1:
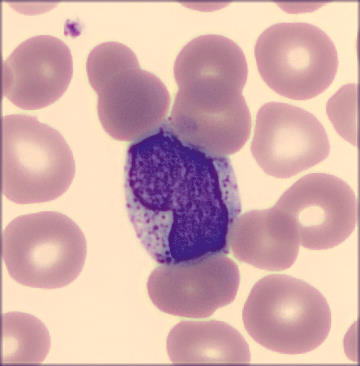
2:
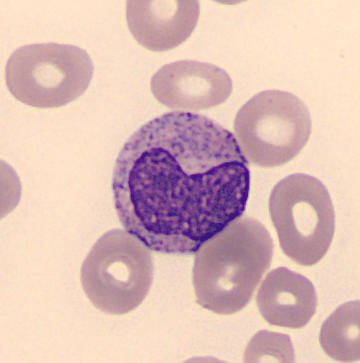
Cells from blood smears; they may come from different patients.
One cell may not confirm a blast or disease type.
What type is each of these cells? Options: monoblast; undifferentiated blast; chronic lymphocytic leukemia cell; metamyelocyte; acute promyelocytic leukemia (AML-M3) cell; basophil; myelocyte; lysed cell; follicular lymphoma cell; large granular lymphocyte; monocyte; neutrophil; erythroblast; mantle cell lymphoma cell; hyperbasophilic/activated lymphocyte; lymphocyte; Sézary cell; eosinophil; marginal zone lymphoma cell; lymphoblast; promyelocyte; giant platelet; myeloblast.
1: metamyelocyte
2: metamyelocyte